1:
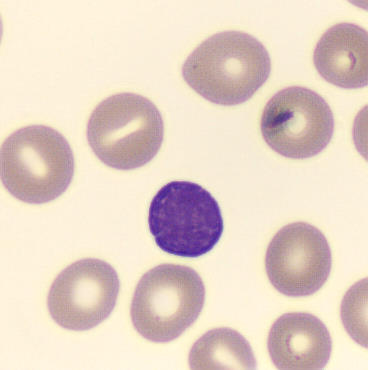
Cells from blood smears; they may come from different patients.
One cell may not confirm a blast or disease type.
Follicular lymphoma cell.
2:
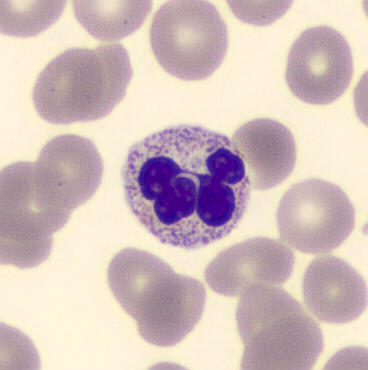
Neutrophil.